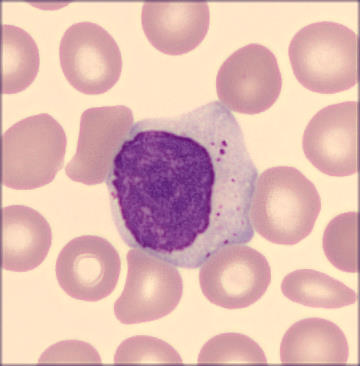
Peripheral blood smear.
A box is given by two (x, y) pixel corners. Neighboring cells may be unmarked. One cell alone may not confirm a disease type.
(108, 102)-(257, 270): large granular lymphocyte